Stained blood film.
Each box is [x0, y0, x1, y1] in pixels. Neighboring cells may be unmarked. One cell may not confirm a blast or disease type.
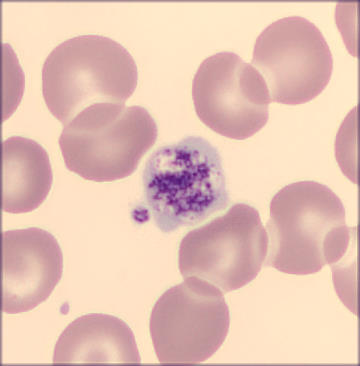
Giant platelet: [142, 135, 228, 232]